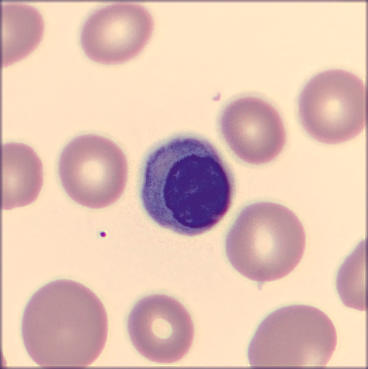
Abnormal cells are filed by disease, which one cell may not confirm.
Blood smear, cell morphology.
Erythroblast.